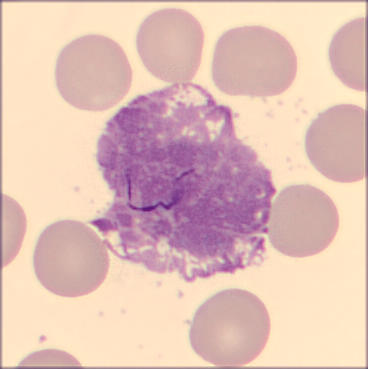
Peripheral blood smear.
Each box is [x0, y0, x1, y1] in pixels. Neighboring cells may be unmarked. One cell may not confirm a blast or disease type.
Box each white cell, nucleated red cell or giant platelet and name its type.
Lysed cell: [92, 76, 272, 284]